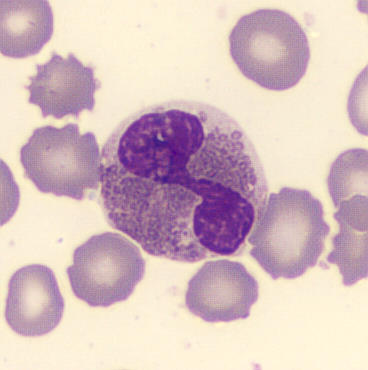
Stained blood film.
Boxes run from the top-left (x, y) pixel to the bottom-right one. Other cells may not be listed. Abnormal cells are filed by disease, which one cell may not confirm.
Eosinophil: (98, 97) to (269, 264)